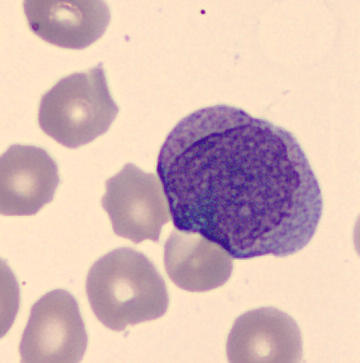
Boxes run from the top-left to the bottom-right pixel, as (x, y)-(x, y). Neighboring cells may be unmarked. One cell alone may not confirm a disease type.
Blood smear, cell morphology.
(155, 103)-(324, 260): acute promyelocytic leukemia (AML-M3) cell